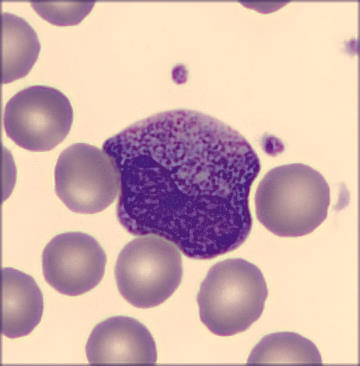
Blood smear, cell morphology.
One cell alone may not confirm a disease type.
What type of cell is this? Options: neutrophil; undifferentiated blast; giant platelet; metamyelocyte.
This is a metamyelocyte.